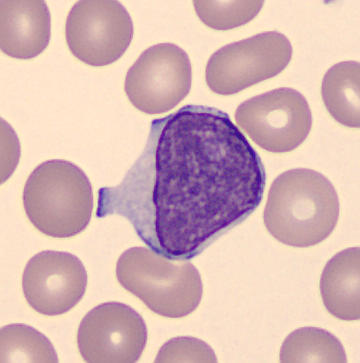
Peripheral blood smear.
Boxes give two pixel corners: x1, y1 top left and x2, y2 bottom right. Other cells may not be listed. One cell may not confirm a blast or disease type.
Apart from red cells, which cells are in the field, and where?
Chronic lymphocytic leukemia cell: x1=112 y1=103 x2=267 y2=262